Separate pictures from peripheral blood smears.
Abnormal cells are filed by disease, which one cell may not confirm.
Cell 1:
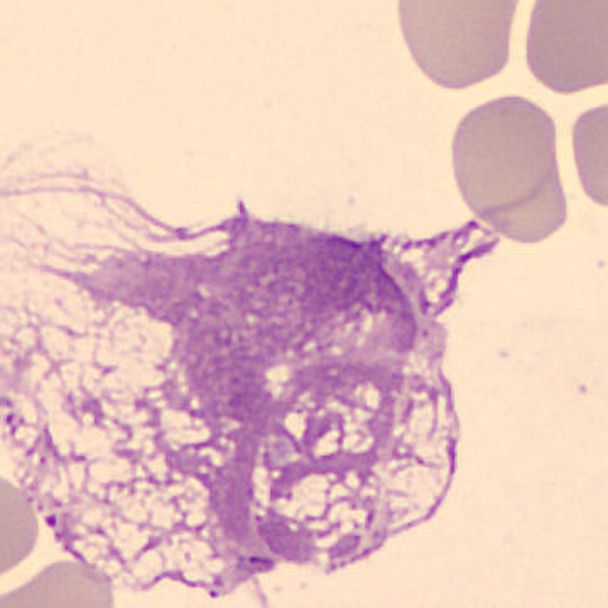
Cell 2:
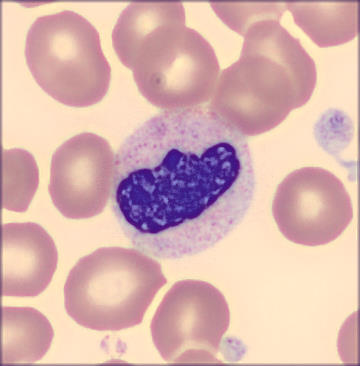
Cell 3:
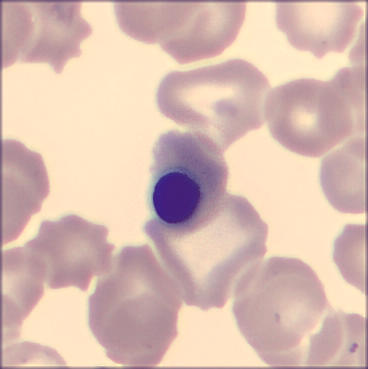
Cell 1: lysed cell
Cell 2: neutrophil
Cell 3: erythroblast